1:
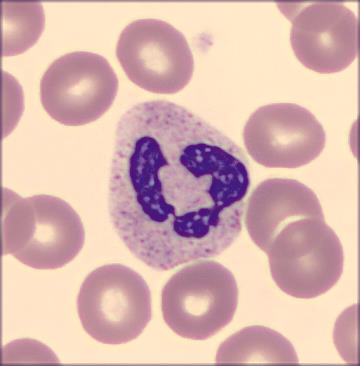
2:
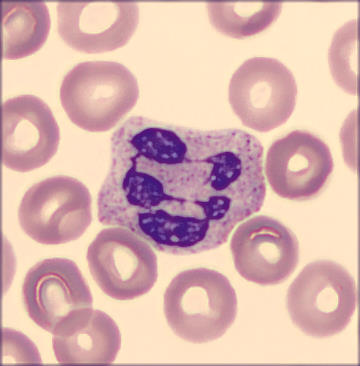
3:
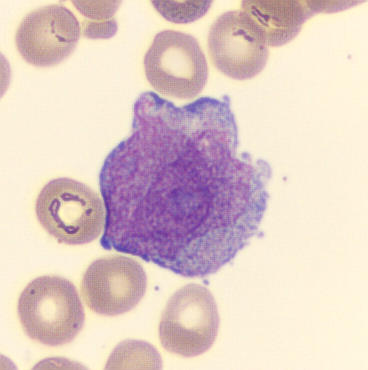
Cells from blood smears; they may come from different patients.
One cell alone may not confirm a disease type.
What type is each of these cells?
1: neutrophil
2: neutrophil
3: acute promyelocytic leukemia (AML-M3) cell